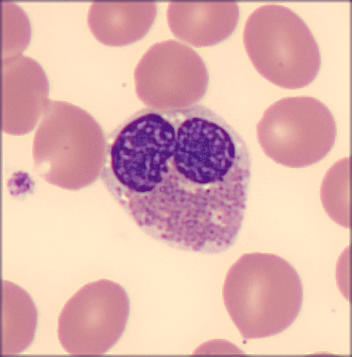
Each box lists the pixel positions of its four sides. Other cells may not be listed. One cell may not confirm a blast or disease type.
Microscope photo of a blood film.
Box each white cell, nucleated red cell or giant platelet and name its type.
Eosinophil: left=102, top=99, right=253, bottom=255